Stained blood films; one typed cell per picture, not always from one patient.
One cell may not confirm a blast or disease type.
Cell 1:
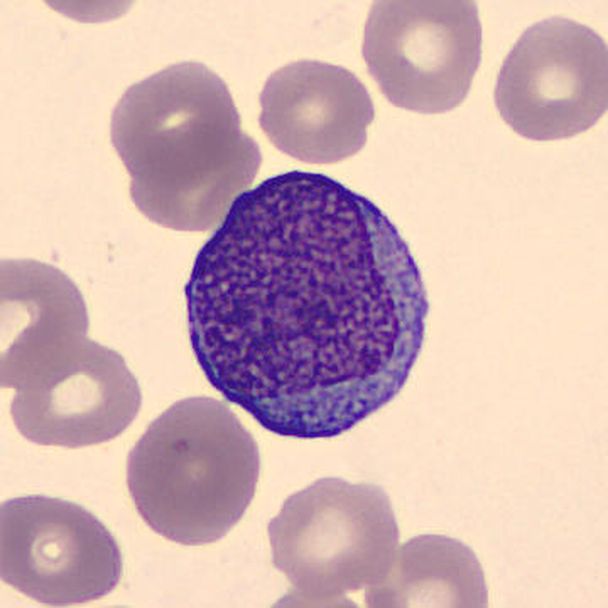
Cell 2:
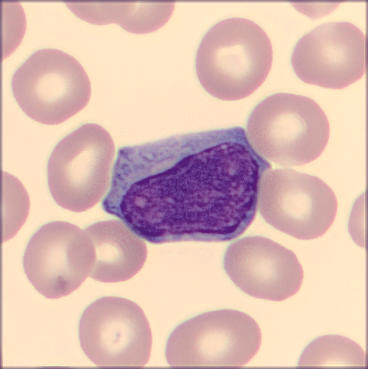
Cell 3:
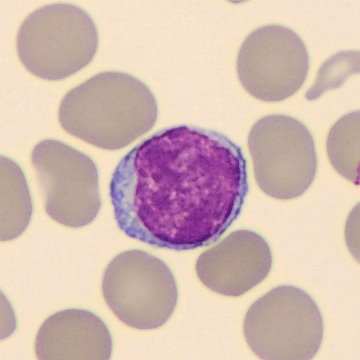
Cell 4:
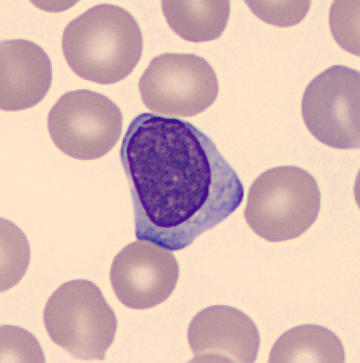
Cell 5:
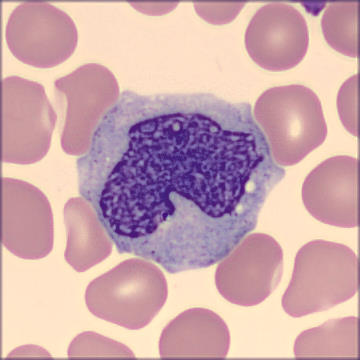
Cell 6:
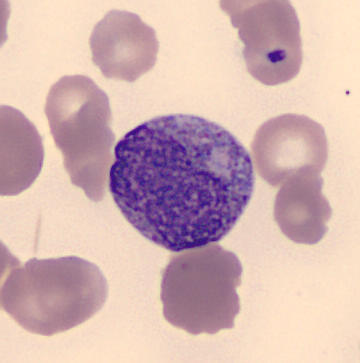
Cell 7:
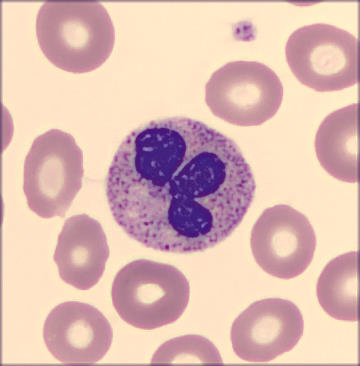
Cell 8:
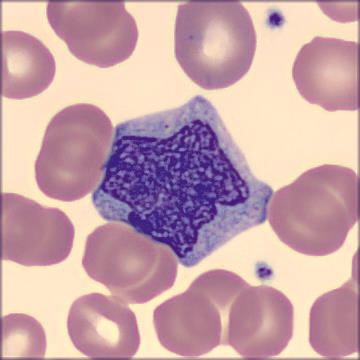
Cell 1: myeloblast
Cell 2: lymphocyte
Cell 3: chronic lymphocytic leukemia cell
Cell 4: hyperbasophilic/activated lymphocyte
Cell 5: monocyte
Cell 6: promyelocyte
Cell 7: neutrophil
Cell 8: monocyte